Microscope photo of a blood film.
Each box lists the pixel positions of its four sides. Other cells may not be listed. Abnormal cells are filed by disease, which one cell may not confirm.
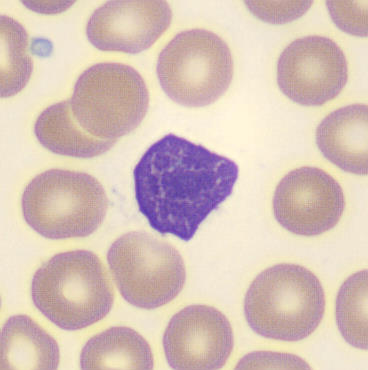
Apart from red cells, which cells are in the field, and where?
Lysed cell: left=129, top=128, right=241, bottom=243